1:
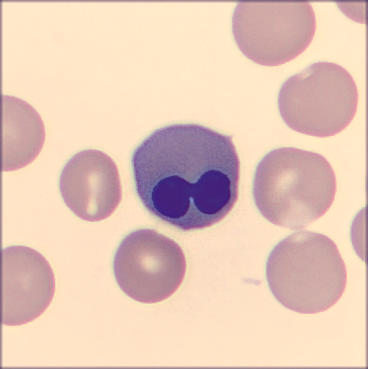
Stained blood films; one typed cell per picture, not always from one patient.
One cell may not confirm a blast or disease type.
Erythroblast.
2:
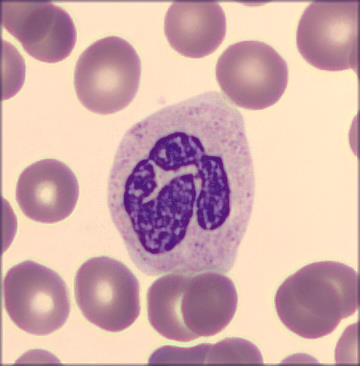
Neutrophil.
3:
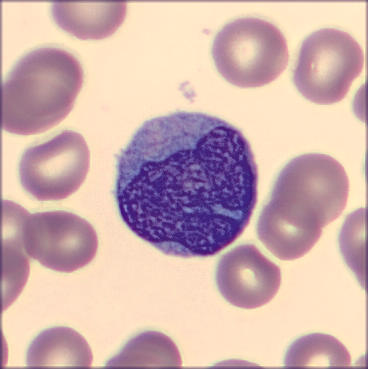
Monocyte.
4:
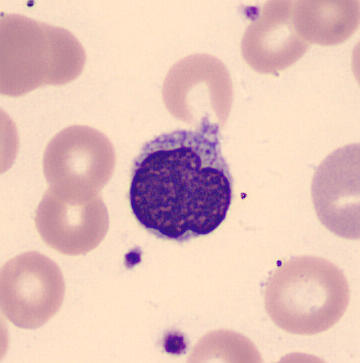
Marginal zone lymphoma cell.
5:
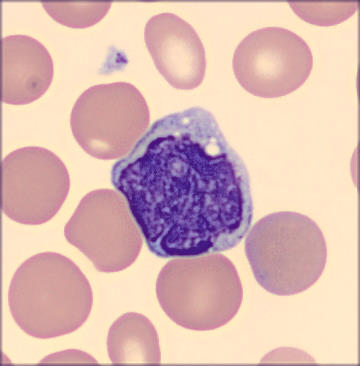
Follicular lymphoma cell.
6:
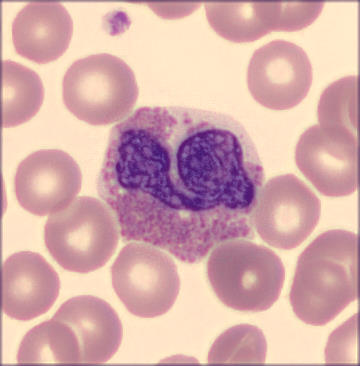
Eosinophil.